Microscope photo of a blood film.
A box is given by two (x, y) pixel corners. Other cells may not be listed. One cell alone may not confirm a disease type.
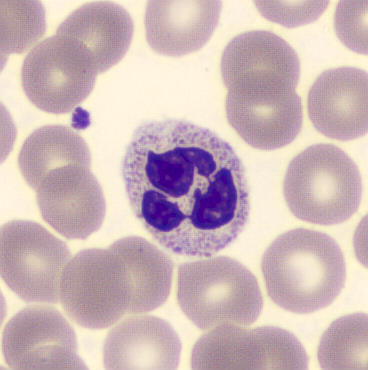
Neutrophil: (121, 117)-(253, 259)